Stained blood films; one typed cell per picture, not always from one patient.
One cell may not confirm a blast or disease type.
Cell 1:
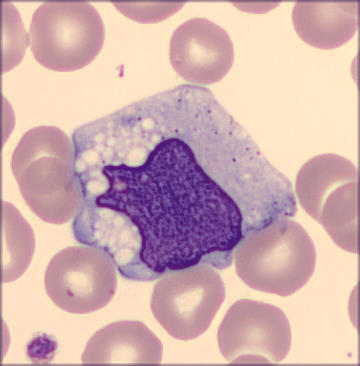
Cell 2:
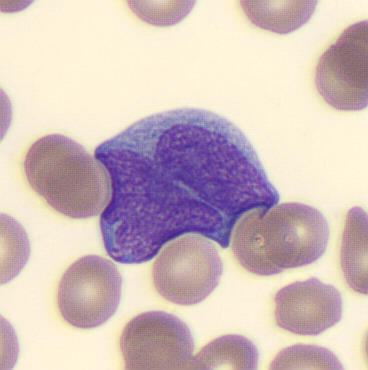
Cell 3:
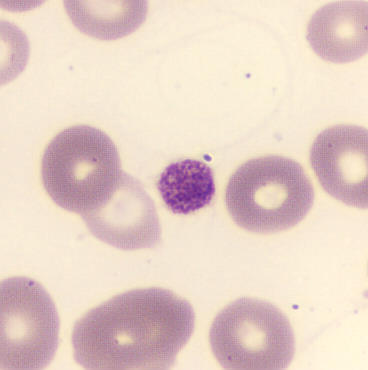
Cell 1: monocyte
Cell 2: myeloblast
Cell 3: giant platelet